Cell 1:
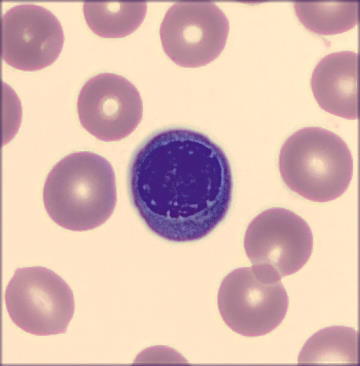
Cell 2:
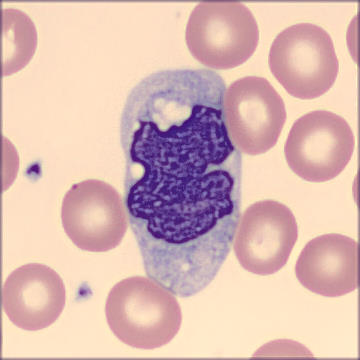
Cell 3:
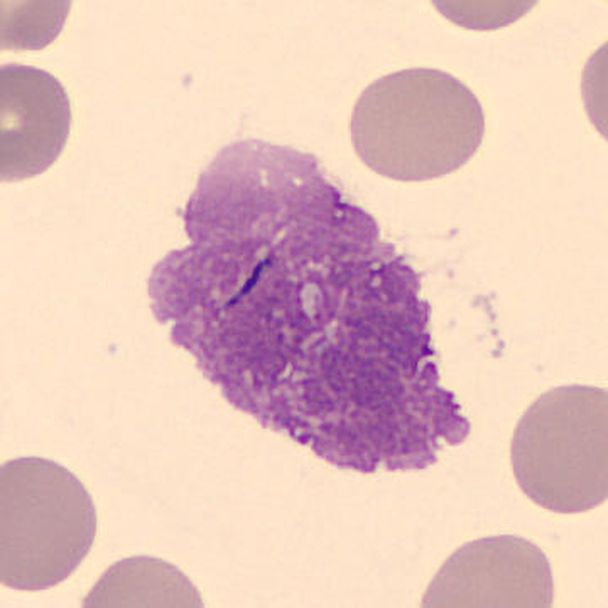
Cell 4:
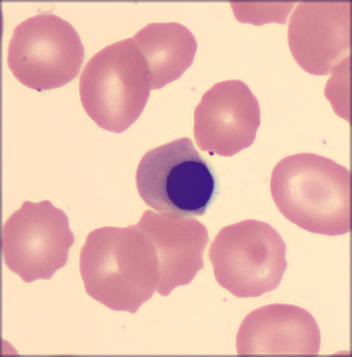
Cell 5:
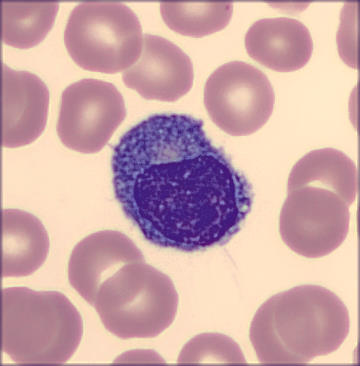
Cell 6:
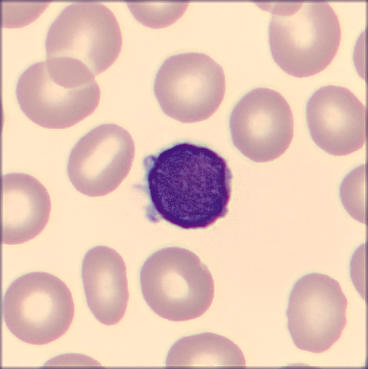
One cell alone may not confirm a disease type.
Stained blood films; one typed cell per picture, not always from one patient.
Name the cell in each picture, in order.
Cell 1: erythroblast
Cell 2: monocyte
Cell 3: lysed cell
Cell 4: erythroblast
Cell 5: hyperbasophilic/activated lymphocyte
Cell 6: lymphocyte